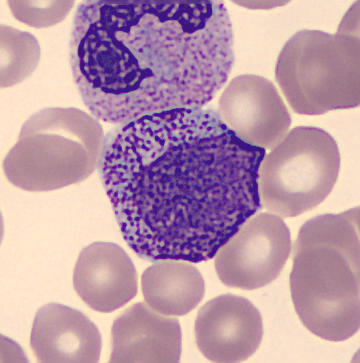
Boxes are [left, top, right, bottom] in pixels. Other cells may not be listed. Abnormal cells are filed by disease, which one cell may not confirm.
Peripheral blood smear.
[98, 104, 263, 263]: promyelocyte